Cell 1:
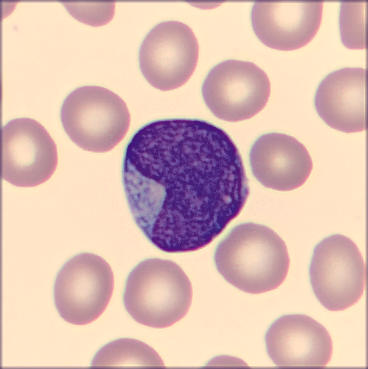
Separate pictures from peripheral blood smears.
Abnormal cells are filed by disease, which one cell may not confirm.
Lymphoblast.
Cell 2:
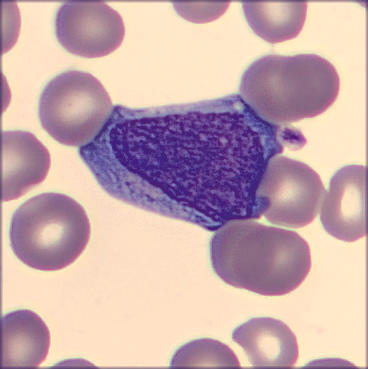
Lymphoblast.
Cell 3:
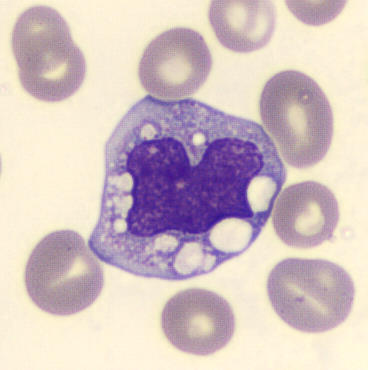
Monocyte.